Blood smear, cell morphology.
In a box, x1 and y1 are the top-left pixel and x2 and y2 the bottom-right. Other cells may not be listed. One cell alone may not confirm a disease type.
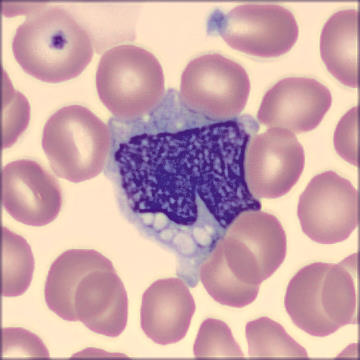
x1=104 y1=88 x2=261 y2=283: monocyte